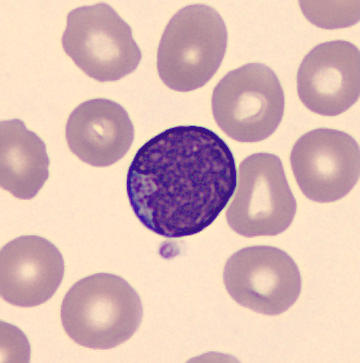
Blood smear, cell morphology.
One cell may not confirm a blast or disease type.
The cell is a lymphoblast.